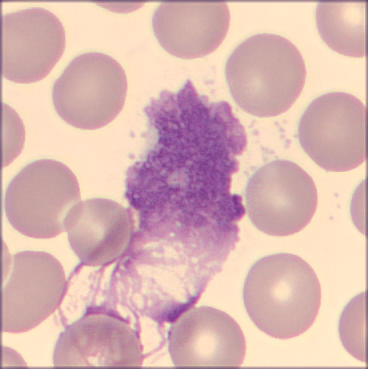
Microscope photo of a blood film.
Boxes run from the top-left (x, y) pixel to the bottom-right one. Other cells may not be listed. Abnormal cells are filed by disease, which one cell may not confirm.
(124, 85) to (244, 310): lysed cell